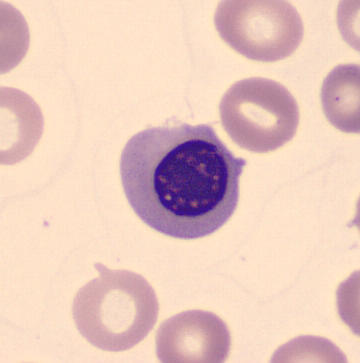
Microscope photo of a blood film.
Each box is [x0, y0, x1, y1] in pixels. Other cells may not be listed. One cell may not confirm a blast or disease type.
Erythroblast: [119, 118, 243, 239]